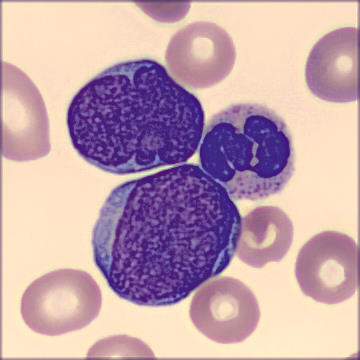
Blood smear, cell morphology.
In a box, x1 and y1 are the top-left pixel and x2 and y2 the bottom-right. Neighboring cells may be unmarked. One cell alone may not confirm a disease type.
Undifferentiated blast: x1=65 y1=56 x2=204 y2=176
Undifferentiated blast: x1=90 y1=165 x2=241 y2=308
Neutrophil: x1=195 y1=100 x2=278 y2=199
3 cells are marked: undifferentiated blast (2) and neutrophil (1).